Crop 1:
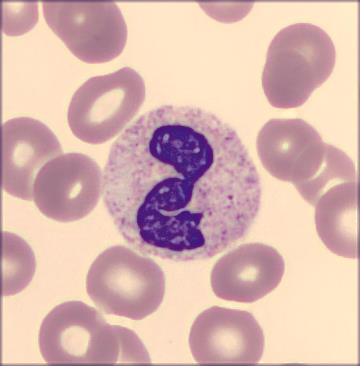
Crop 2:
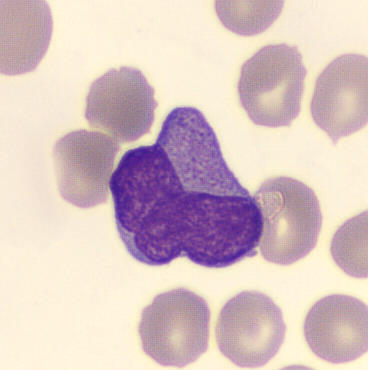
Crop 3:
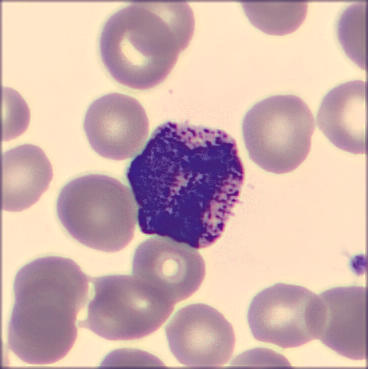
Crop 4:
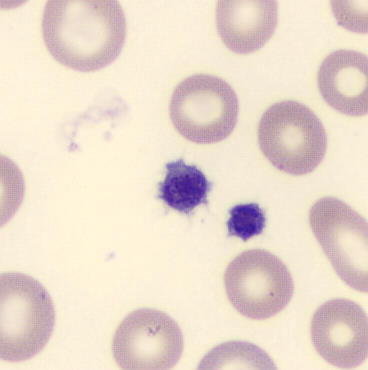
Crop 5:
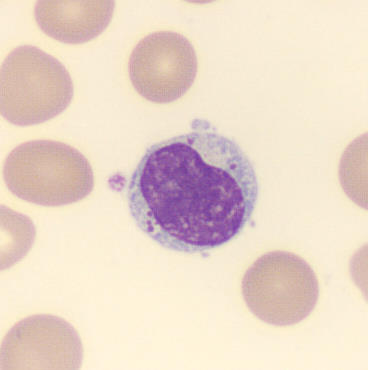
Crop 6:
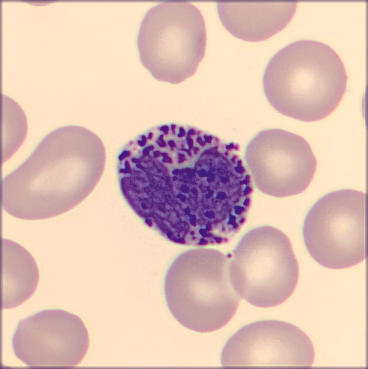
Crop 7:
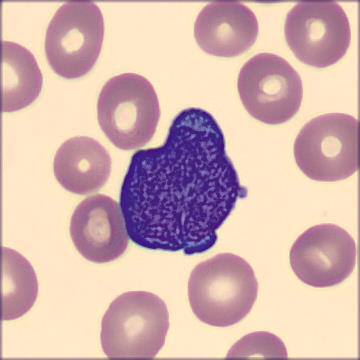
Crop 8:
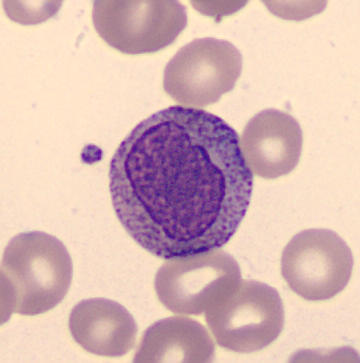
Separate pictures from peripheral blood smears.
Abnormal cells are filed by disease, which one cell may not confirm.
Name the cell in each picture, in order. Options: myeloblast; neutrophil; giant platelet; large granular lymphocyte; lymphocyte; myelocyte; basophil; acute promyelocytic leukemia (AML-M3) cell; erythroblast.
Crop 1: neutrophil
Crop 2: acute promyelocytic leukemia (AML-M3) cell
Crop 3: basophil
Crop 4: giant platelet
Crop 5: large granular lymphocyte
Crop 6: basophil
Crop 7: acute promyelocytic leukemia (AML-M3) cell
Crop 8: myelocyte